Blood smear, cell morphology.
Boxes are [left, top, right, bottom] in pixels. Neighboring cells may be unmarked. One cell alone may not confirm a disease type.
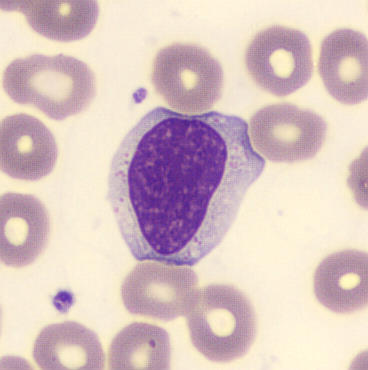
[104, 106, 265, 268]: hyperbasophilic/activated lymphocyte